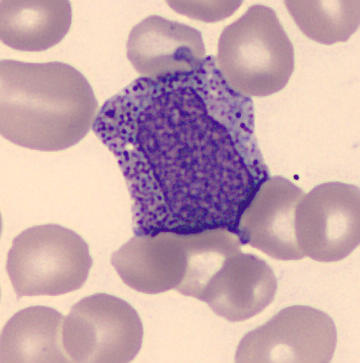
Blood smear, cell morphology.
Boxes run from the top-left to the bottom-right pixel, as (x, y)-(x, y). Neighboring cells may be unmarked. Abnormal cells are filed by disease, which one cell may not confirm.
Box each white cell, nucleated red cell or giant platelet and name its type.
Promyelocyte: (94, 50)-(270, 240)